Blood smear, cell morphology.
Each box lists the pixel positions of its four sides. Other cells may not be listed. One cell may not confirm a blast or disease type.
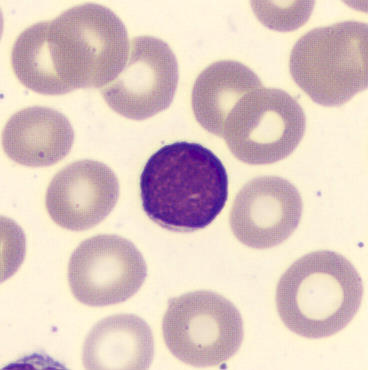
left=137, top=137, right=228, bottom=234: mantle cell lymphoma cell